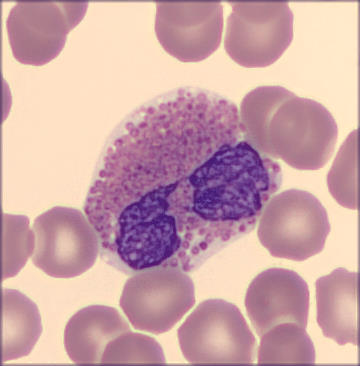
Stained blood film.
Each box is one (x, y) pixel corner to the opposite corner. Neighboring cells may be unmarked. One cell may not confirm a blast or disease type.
(83, 84) to (279, 277): eosinophil